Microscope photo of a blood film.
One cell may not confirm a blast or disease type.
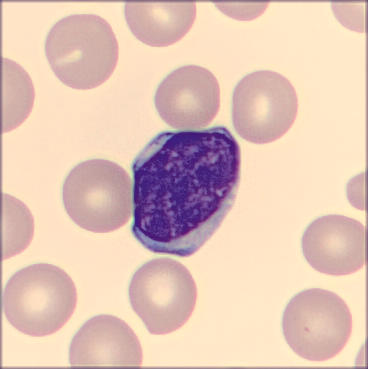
The cell is a chronic lymphocytic leukemia cell.